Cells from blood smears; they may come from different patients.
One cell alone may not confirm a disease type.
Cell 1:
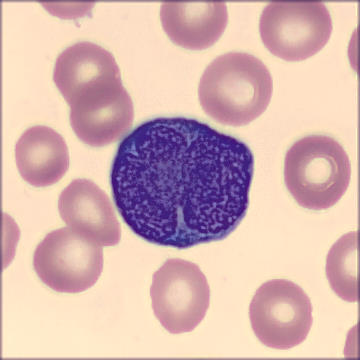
Acute promyelocytic leukemia (AML-M3) cell.
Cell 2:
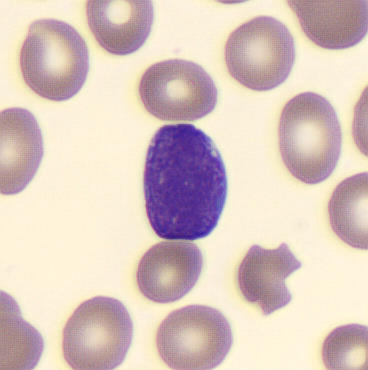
Lymphoblast.